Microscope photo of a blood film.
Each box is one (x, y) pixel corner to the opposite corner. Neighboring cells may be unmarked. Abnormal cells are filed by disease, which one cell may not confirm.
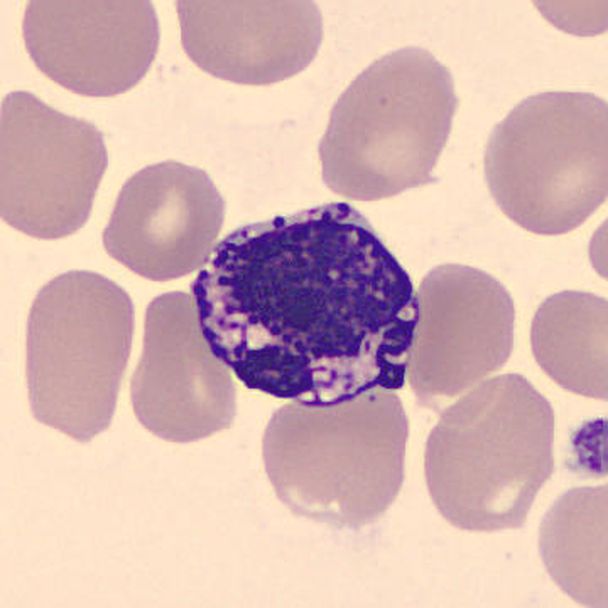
Basophil: (195, 198) to (420, 407)